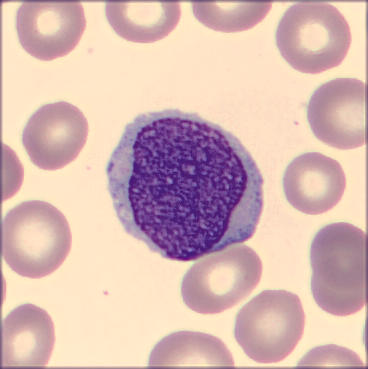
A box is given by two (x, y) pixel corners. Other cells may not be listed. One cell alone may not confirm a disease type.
Stained blood film.
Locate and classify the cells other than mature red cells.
Myeloblast: (103, 107)-(261, 263)